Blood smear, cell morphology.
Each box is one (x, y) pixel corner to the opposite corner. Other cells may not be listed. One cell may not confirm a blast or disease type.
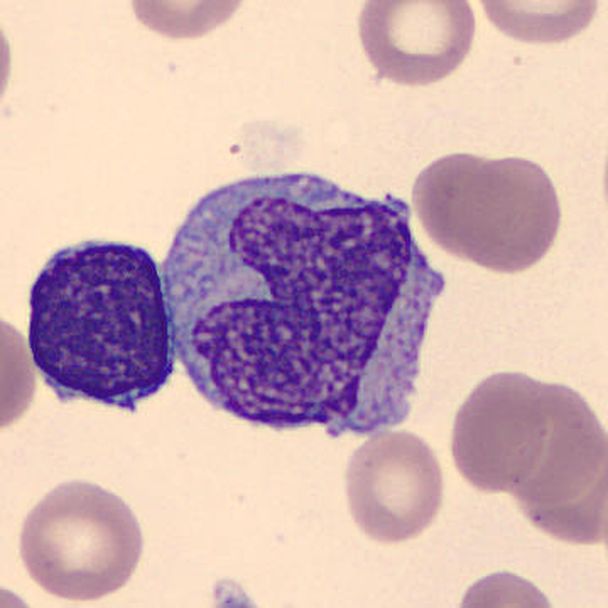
Lymphocyte: (14, 192) to (170, 400)
Monoblast: (160, 165) to (442, 439)